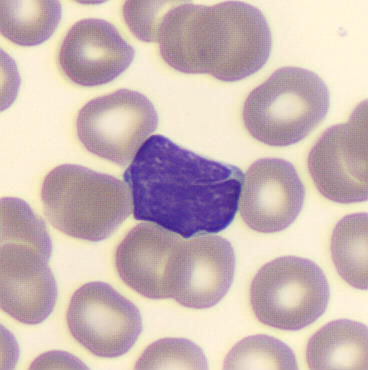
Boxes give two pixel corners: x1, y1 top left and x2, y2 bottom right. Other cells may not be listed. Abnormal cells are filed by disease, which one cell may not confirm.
Microscope photo of a blood film.
x1=123 y1=134 x2=245 y2=239: follicular lymphoma cell